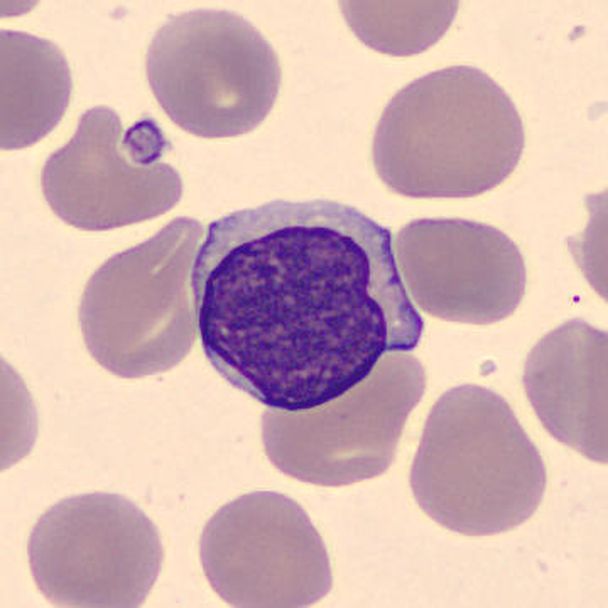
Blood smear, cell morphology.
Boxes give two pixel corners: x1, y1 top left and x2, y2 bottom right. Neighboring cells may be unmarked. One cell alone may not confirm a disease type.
x1=192 y1=190 x2=424 y2=471: marginal zone lymphoma cell